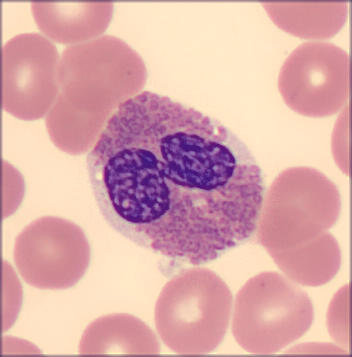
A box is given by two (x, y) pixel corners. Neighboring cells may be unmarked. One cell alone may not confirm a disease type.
Stained blood film.
(86, 89)-(261, 272): eosinophil